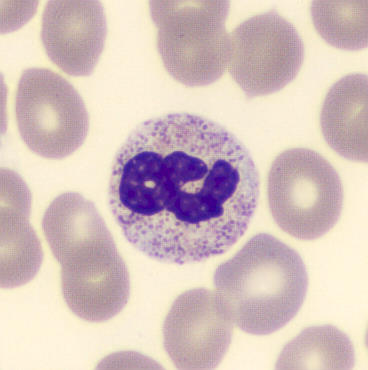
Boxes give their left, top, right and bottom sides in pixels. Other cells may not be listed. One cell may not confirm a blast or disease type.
Stained blood film.
left=105, top=110, right=260, bottom=266: neutrophil